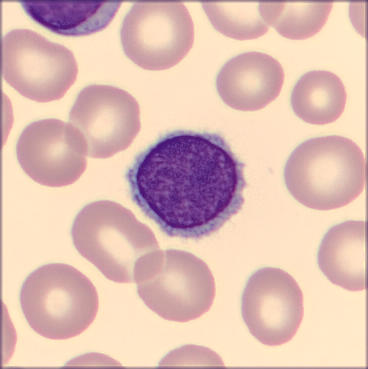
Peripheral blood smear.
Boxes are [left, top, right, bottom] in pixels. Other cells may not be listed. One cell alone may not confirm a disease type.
Lymphocyte: [126, 126, 245, 240]